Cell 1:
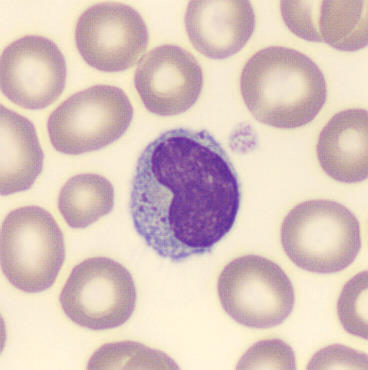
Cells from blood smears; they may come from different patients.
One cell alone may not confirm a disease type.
Large granular lymphocyte.
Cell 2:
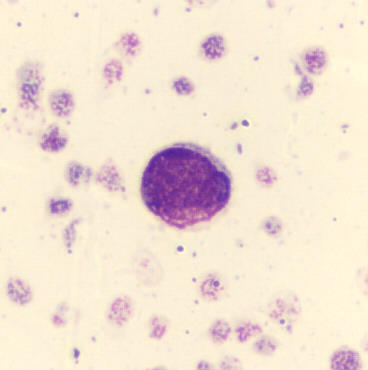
Lysed cell.